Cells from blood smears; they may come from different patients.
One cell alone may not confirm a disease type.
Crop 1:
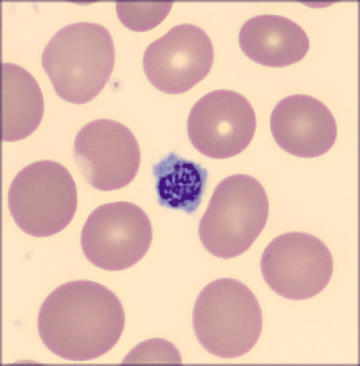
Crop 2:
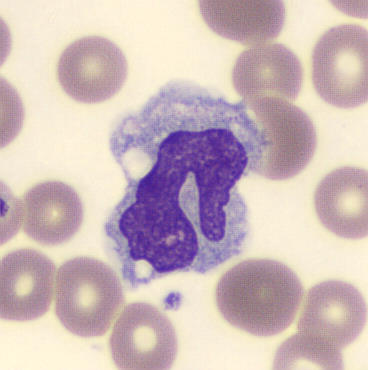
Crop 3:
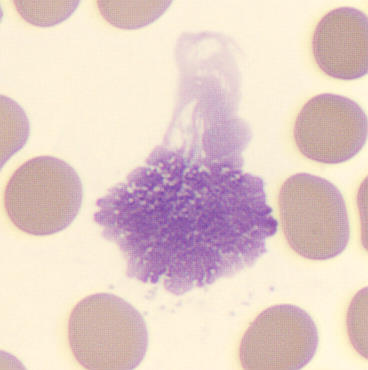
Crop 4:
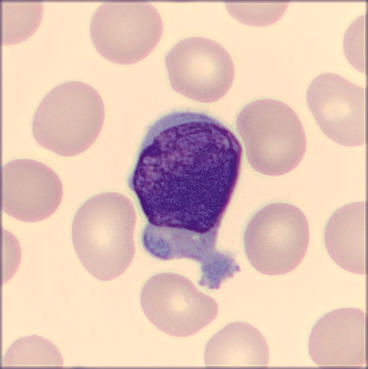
Crop 1: giant platelet
Crop 2: monocyte
Crop 3: lysed cell
Crop 4: Sézary cell